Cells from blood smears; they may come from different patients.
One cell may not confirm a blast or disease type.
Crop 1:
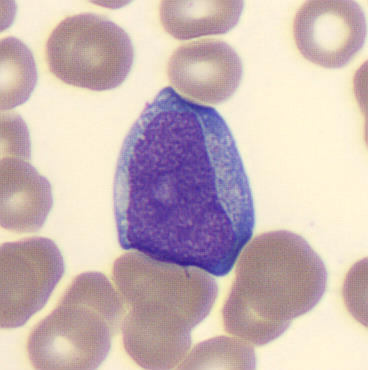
Undifferentiated blast.
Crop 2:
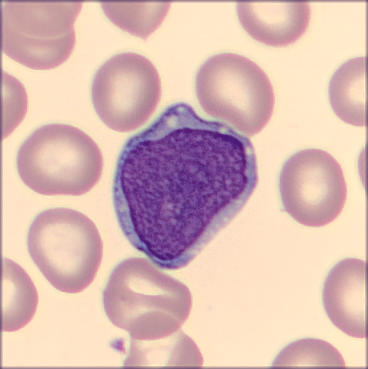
Lymphoblast.
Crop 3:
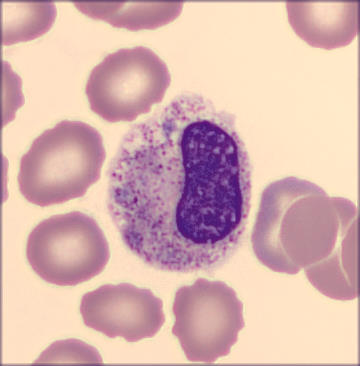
Metamyelocyte.
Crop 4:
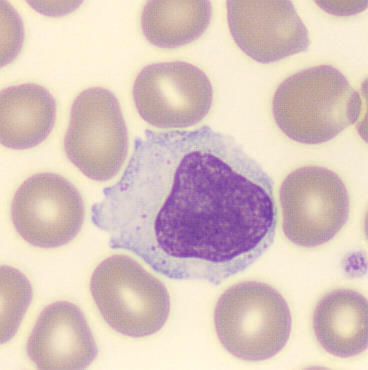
Large granular lymphocyte.